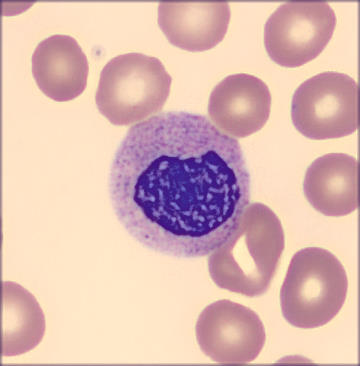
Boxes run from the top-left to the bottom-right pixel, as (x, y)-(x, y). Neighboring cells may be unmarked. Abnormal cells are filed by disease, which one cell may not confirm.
Microscope photo of a blood film.
Metamyelocyte: (105, 110)-(250, 260)